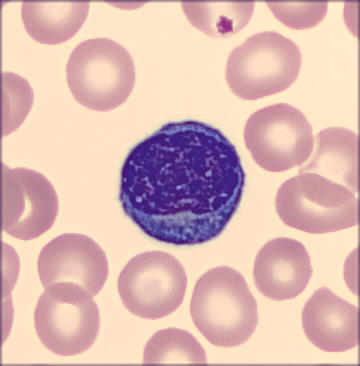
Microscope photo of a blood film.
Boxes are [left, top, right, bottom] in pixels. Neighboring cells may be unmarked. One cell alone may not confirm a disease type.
[117, 116, 247, 247]: hyperbasophilic/activated lymphocyte